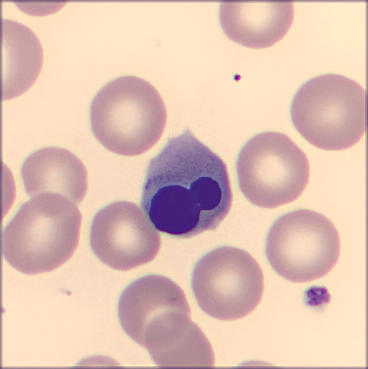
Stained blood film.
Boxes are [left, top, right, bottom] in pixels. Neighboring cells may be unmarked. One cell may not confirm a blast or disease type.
[141, 133, 233, 238]: erythroblast